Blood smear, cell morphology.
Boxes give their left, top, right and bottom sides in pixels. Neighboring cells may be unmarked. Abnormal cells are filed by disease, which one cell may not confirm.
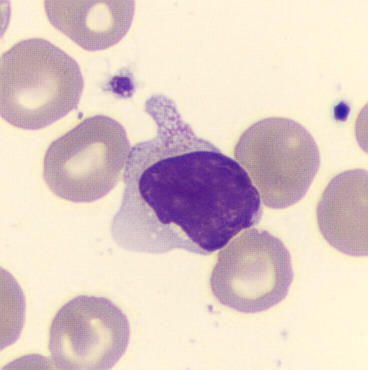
Large granular lymphocyte: left=110, top=73, right=261, bottom=205